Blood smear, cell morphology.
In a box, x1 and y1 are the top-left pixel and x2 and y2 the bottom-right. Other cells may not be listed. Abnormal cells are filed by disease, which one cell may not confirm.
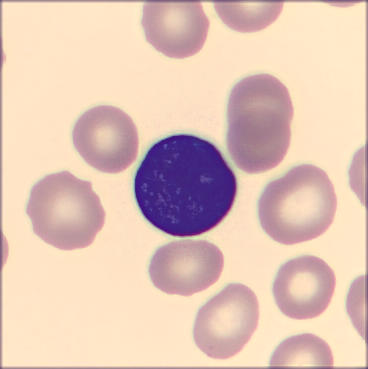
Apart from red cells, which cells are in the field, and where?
Lymphoblast: x1=131 y1=130 x2=238 y2=238